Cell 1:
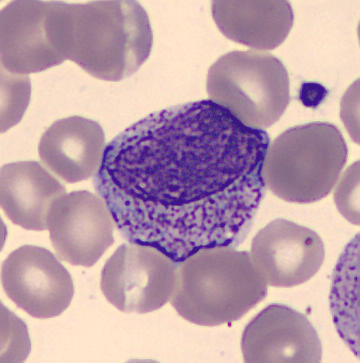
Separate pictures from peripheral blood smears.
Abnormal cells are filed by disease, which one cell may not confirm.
Promyelocyte.
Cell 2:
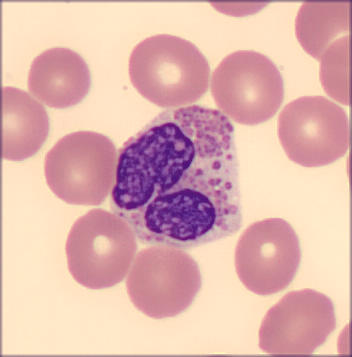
Eosinophil.
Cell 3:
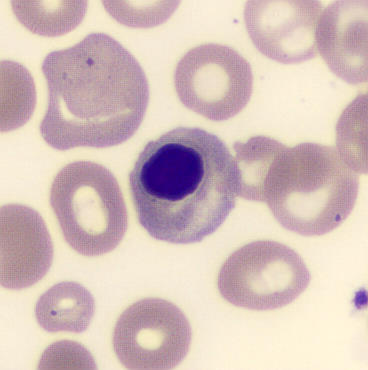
Erythroblast.
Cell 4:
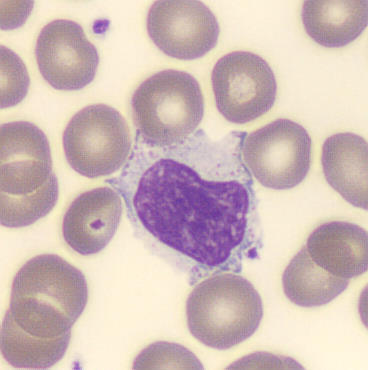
Large granular lymphocyte.